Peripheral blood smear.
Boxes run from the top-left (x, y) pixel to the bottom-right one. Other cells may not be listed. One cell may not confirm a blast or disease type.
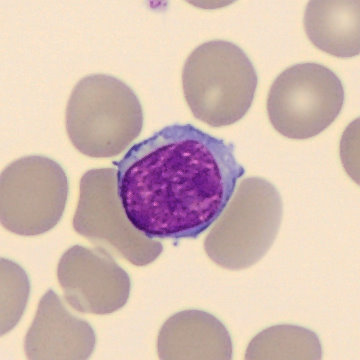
Chronic lymphocytic leukemia cell: (115, 121) to (244, 241)